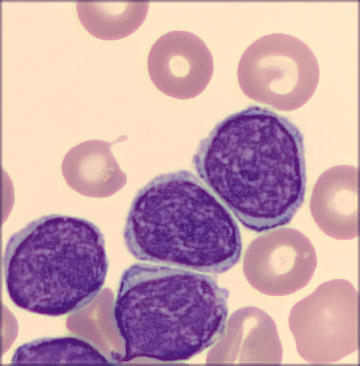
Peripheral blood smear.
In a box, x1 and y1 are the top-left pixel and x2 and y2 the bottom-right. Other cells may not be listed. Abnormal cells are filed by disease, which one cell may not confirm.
4 cells are marked: chronic lymphocytic leukemia cell (4).
Chronic lymphocytic leukemia cell: x1=3 y1=212 x2=109 y2=316
Chronic lymphocytic leukemia cell: x1=111 y1=262 x2=227 y2=363
Chronic lymphocytic leukemia cell: x1=124 y1=170 x2=240 y2=276
Chronic lymphocytic leukemia cell: x1=194 y1=105 x2=308 y2=230